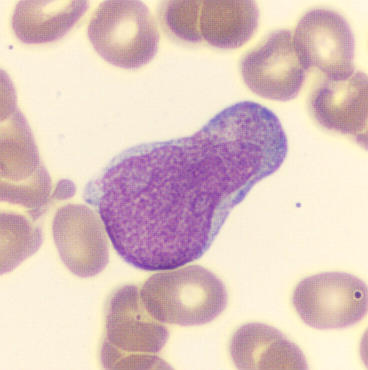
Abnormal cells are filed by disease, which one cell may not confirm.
Blood smear, cell morphology.
Classified as an acute promyelocytic leukemia (AML-M3) cell.